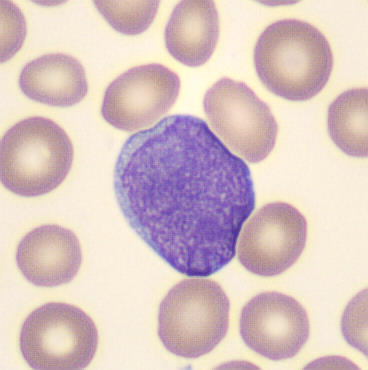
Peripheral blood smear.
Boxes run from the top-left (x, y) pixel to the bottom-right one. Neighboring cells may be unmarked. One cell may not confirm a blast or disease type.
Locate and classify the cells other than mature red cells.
Undifferentiated blast: (109, 112) to (257, 277)